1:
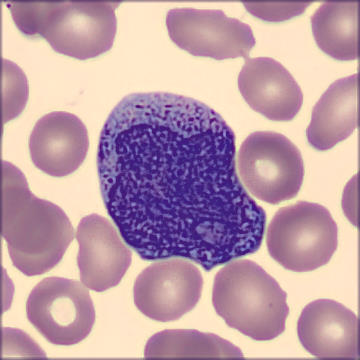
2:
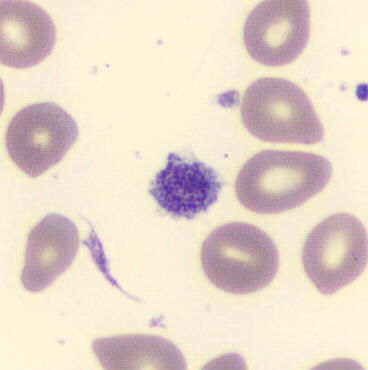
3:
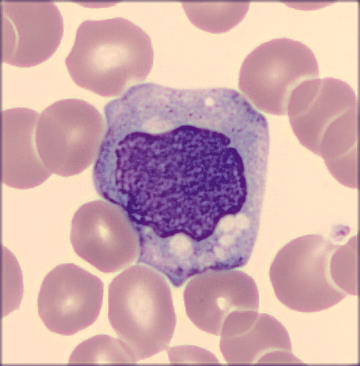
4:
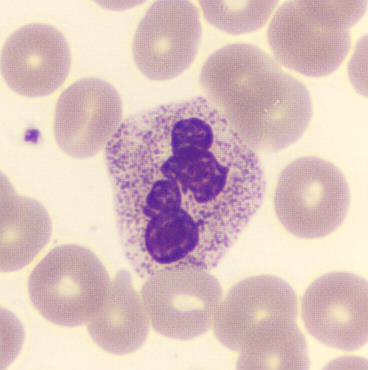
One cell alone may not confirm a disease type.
Separate pictures from peripheral blood smears.
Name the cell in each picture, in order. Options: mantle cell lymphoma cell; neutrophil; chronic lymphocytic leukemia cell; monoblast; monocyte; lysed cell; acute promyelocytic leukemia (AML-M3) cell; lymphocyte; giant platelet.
1: acute promyelocytic leukemia (AML-M3) cell
2: giant platelet
3: monocyte
4: neutrophil